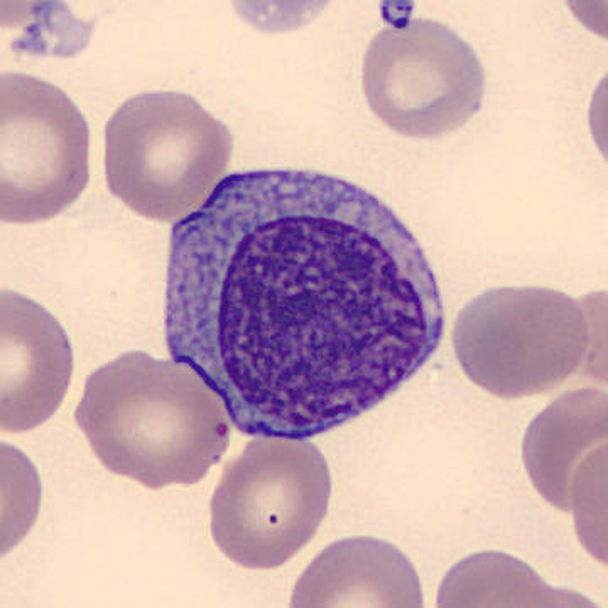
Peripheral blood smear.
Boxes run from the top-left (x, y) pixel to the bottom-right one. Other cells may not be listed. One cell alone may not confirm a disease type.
(161, 161) to (444, 440): monoblast